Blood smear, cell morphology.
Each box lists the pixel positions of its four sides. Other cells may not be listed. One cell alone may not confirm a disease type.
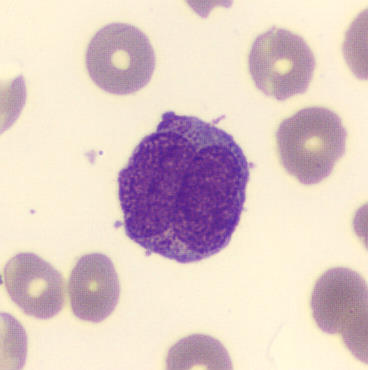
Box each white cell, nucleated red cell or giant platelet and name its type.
Acute promyelocytic leukemia (AML-M3) cell: left=114, top=111, right=254, bottom=266